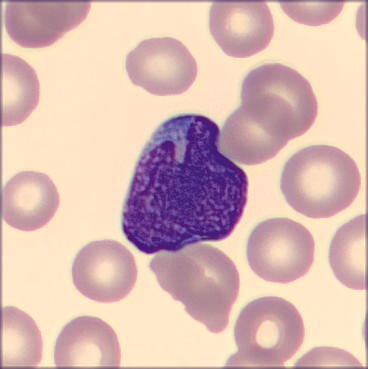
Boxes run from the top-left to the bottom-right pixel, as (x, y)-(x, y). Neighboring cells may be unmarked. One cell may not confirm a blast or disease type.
Stained blood film.
Lymphoblast: (120, 108)-(248, 257)